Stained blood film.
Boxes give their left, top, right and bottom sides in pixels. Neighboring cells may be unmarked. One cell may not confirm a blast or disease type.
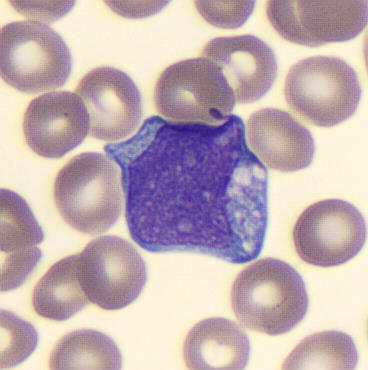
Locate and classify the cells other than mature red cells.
Myeloblast: left=101, top=107, right=275, bottom=267